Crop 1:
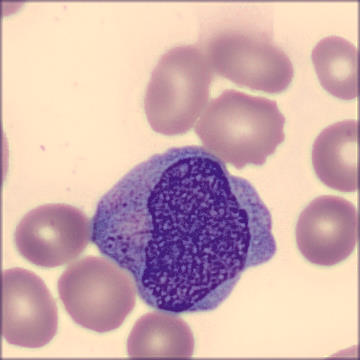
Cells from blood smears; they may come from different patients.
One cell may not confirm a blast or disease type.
Acute promyelocytic leukemia (AML-M3) cell.
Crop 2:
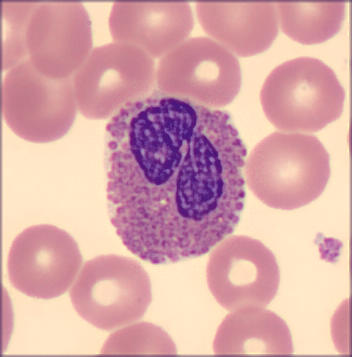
Eosinophil.
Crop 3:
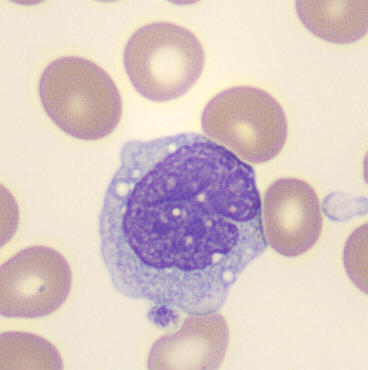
Monocyte.